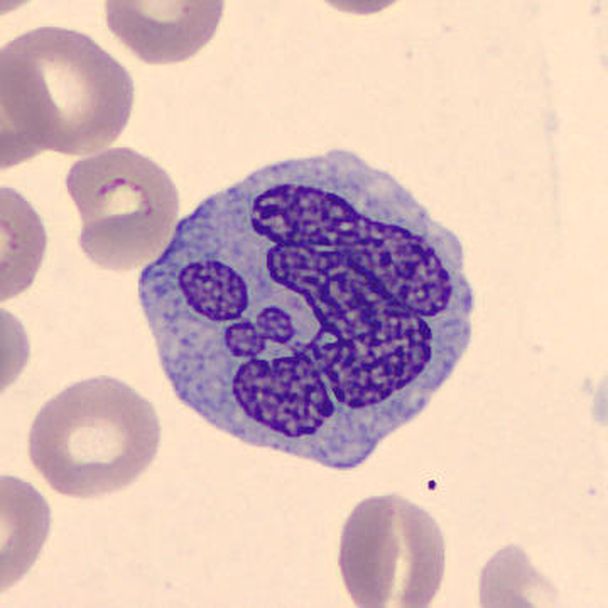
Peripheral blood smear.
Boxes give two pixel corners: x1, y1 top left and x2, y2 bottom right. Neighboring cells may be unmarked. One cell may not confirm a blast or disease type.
Monocyte: x1=140 y1=143 x2=476 y2=476